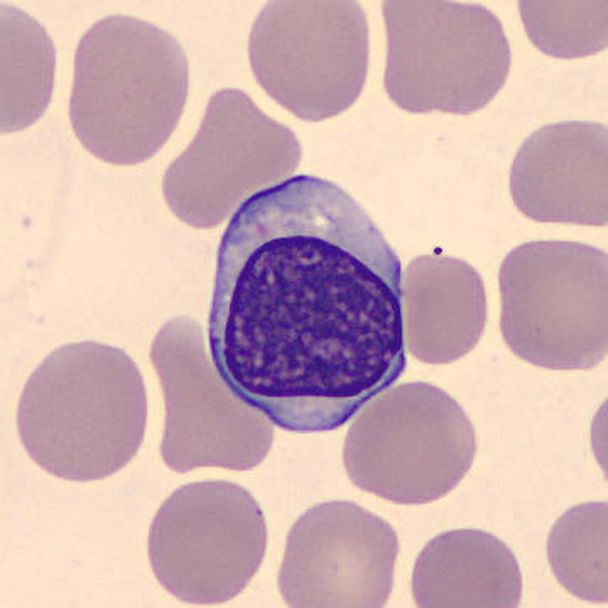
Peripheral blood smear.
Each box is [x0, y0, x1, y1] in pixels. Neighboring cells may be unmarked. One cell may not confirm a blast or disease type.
Hyperbasophilic/activated lymphocyte: [208, 172, 404, 431]